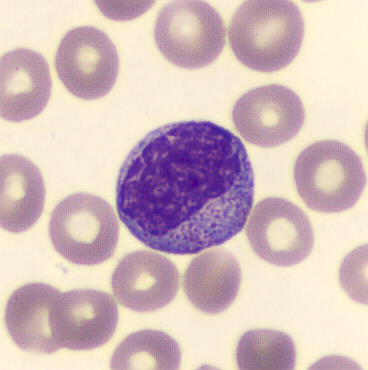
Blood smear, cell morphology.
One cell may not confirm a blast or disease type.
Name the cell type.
The cell is a promyelocyte.